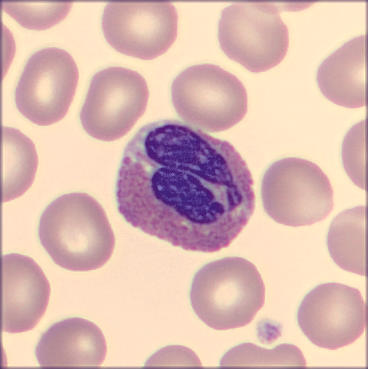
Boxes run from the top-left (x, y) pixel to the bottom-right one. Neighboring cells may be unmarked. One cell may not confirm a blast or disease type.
Microscope photo of a blood film.
Eosinophil: (112, 119) to (255, 255)